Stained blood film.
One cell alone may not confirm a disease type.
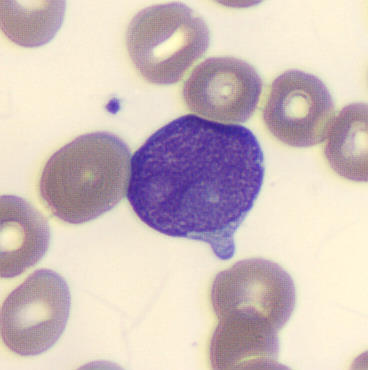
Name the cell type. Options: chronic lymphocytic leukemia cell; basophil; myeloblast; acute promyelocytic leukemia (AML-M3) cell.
The cell is a myeloblast.